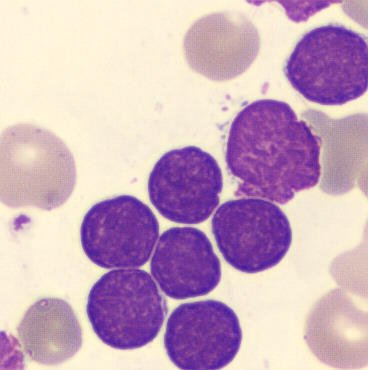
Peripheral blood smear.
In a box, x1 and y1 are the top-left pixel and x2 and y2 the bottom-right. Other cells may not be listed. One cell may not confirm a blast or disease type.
Follicular lymphoma cell: x1=76 y1=282 x2=144 y2=345
Follicular lymphoma cell: x1=78 y1=193 x2=157 y2=269
Follicular lymphoma cell: x1=146 y1=140 x2=223 y2=224
Follicular lymphoma cell: x1=150 y1=224 x2=223 y2=299
Follicular lymphoma cell: x1=161 y1=298 x2=244 y2=369
Follicular lymphoma cell: x1=202 y1=187 x2=311 y2=262
Follicular lymphoma cell: x1=223 y1=98 x2=319 y2=203
Follicular lymphoma cell: x1=281 y1=24 x2=366 y2=107
8 cells are marked: follicular lymphoma cell (8).